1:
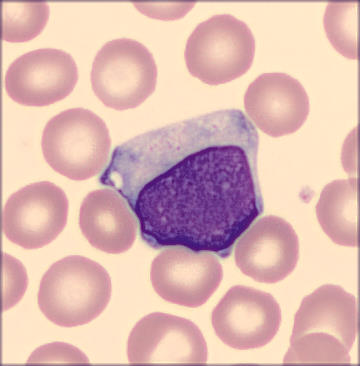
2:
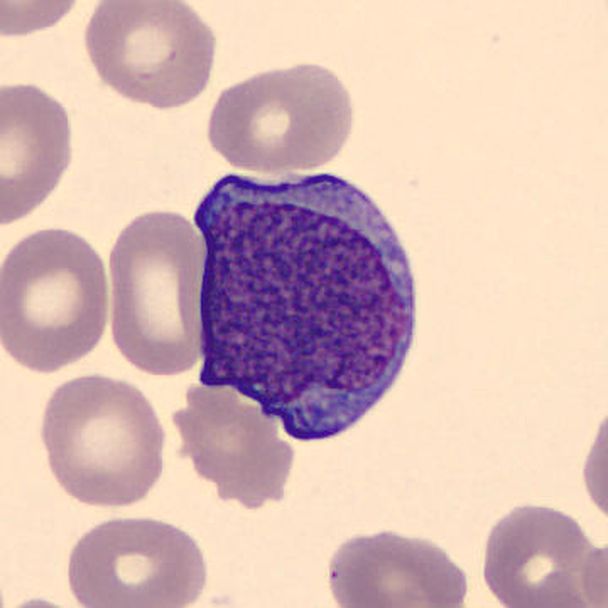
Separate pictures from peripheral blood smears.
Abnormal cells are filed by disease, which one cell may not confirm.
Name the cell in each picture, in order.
1: hyperbasophilic/activated lymphocyte
2: myeloblast